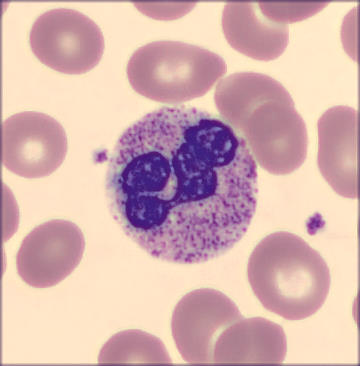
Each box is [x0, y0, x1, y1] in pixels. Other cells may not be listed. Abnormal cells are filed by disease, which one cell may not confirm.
Stained blood film.
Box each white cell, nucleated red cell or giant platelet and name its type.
Neutrophil: [103, 104, 260, 266]